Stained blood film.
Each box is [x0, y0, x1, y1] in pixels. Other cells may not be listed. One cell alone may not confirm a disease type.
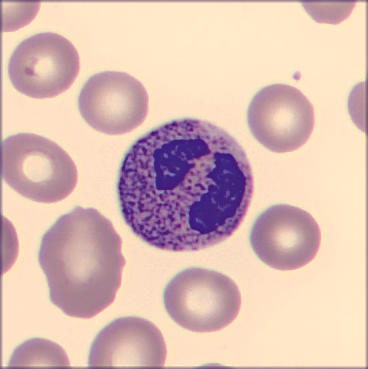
Neutrophil: [113, 116, 255, 255]